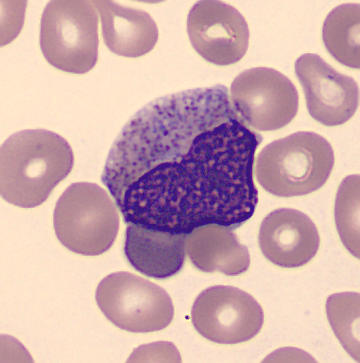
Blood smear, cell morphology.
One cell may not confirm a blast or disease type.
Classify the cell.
This is a metamyelocyte.